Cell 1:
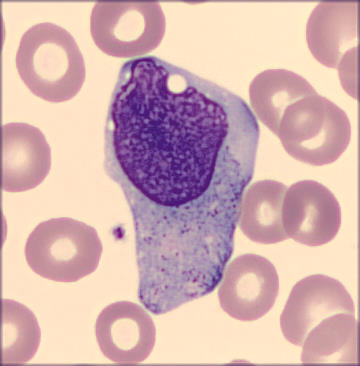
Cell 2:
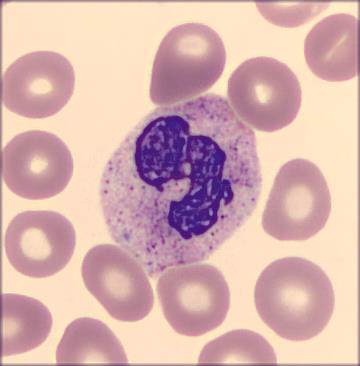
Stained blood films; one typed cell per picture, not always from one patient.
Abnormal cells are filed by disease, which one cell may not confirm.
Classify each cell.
Cell 1: monocyte
Cell 2: neutrophil